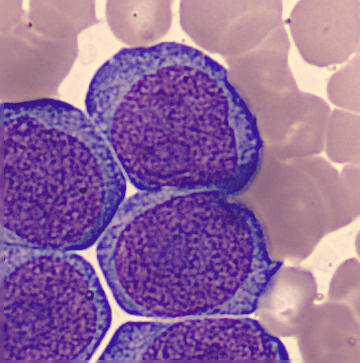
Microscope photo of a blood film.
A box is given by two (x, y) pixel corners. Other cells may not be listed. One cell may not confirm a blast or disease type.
(84, 40)-(263, 201): monoblast
(95, 186)-(279, 331): monoblast